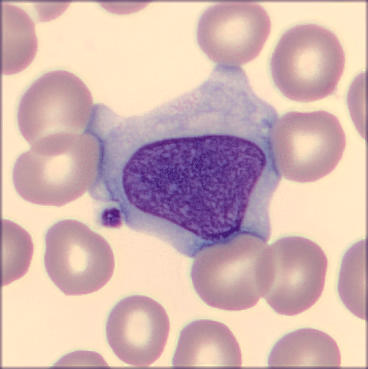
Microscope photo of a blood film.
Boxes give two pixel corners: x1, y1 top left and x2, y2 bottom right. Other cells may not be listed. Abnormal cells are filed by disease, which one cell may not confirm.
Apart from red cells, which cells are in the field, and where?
Hyperbasophilic/activated lymphocyte: x1=99 y1=69 x2=281 y2=259